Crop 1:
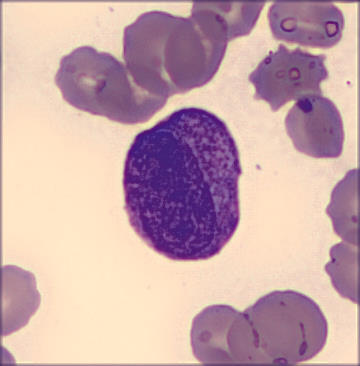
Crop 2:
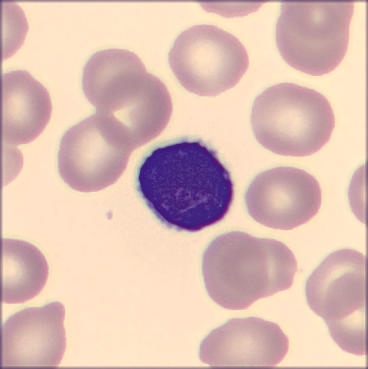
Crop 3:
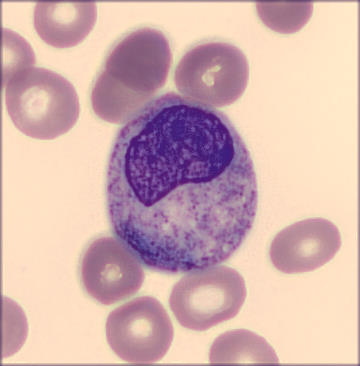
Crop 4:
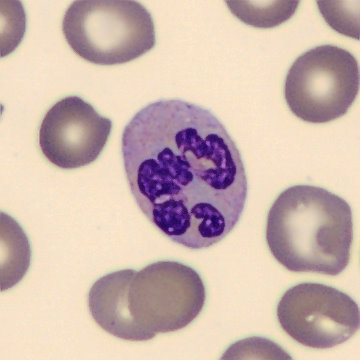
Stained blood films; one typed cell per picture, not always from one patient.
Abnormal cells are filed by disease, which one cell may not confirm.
Crop 1: acute promyelocytic leukemia (AML-M3) cell
Crop 2: lymphocyte
Crop 3: metamyelocyte
Crop 4: neutrophil